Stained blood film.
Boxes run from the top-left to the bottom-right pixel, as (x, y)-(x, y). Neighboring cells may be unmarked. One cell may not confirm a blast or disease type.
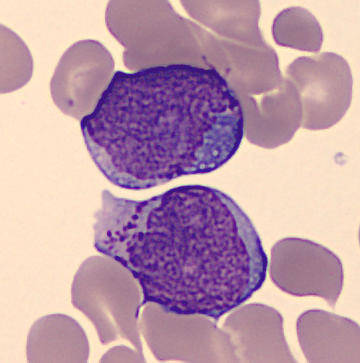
Myeloblast: (79, 41)-(245, 191)
Myeloblast: (107, 181)-(268, 318)